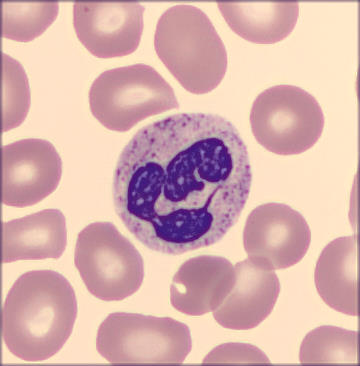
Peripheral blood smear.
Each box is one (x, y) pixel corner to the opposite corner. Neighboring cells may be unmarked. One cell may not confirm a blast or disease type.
(111, 110) to (253, 258): neutrophil